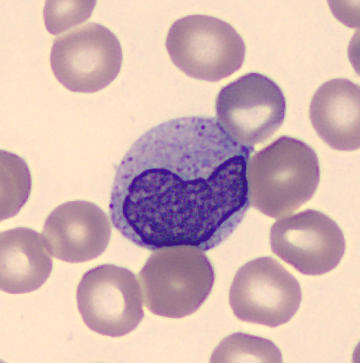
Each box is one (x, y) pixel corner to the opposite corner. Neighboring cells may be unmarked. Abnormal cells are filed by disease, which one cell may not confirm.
Blood smear, cell morphology.
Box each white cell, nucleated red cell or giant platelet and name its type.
Metamyelocyte: (107, 116) to (252, 257)